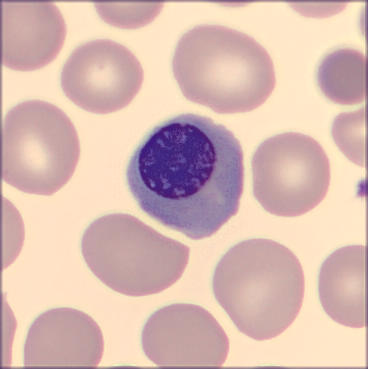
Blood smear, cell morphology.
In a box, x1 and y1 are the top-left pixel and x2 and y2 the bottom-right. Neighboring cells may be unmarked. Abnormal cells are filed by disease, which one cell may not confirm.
Erythroblast: x1=126 y1=112 x2=244 y2=239